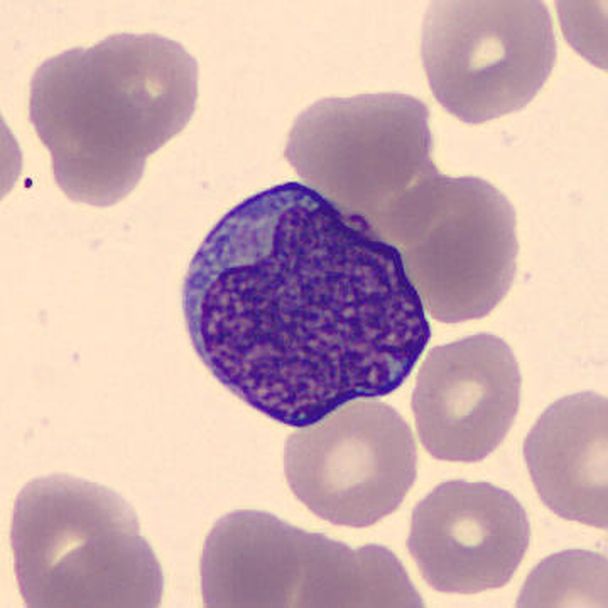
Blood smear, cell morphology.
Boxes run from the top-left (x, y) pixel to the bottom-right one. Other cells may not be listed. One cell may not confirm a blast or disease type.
Myeloblast: (177, 175) to (427, 429)